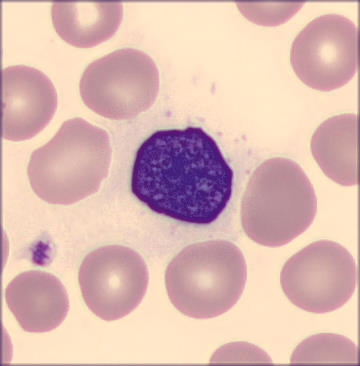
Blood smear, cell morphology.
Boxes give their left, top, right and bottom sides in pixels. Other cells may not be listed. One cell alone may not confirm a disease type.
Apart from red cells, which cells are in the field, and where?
Lysed cell: left=129, top=123, right=235, bottom=226